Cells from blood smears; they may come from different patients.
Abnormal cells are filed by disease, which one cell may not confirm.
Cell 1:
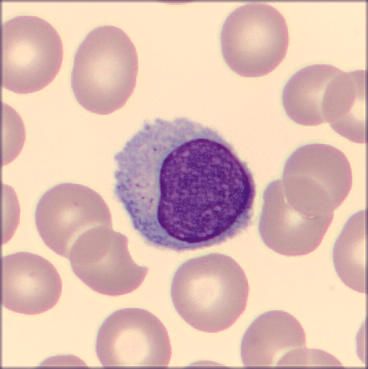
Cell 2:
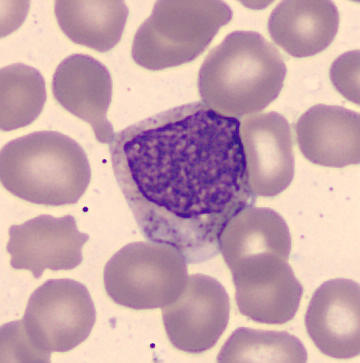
Cell 1: large granular lymphocyte
Cell 2: myelocyte